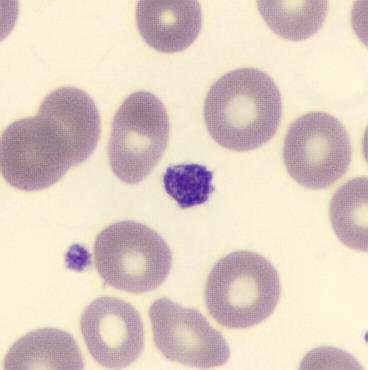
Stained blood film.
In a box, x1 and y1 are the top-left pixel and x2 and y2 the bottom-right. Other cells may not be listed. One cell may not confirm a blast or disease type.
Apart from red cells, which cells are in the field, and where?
Giant platelet: x1=145 y1=140 x2=225 y2=205